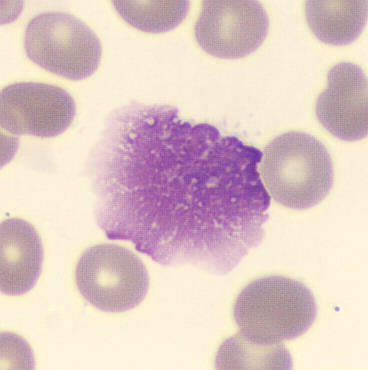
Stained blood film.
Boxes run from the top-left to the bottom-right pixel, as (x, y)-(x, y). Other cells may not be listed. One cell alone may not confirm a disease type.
Lysed cell: (87, 100)-(272, 276)